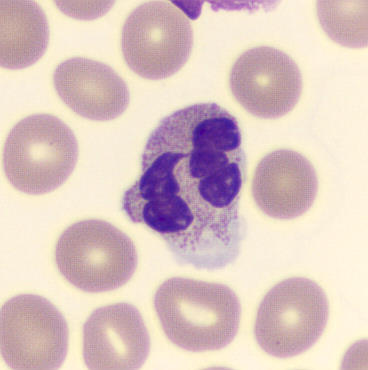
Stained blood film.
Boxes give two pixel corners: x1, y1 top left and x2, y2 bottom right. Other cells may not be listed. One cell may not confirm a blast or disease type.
x1=120 y1=101 x2=251 y2=271: neutrophil